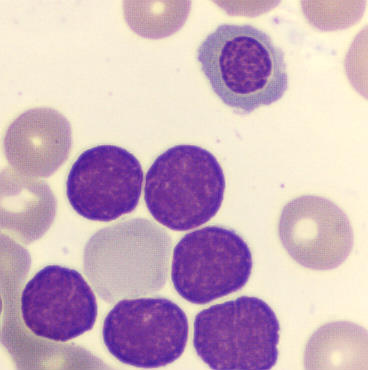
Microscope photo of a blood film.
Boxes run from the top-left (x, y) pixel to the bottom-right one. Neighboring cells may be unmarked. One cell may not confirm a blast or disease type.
5 cells are marked: follicular lymphoma cell (4) and erythroblast (1).
(12, 265) to (100, 348): follicular lymphoma cell
(47, 125) to (139, 218): follicular lymphoma cell
(142, 134) to (228, 223): follicular lymphoma cell
(153, 223) to (267, 293): follicular lymphoma cell
(187, 8) to (291, 117): erythroblast